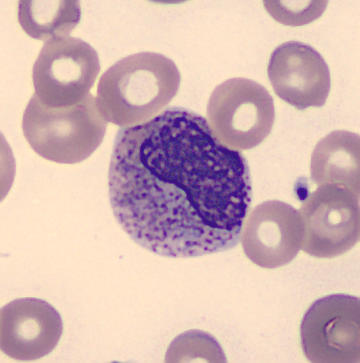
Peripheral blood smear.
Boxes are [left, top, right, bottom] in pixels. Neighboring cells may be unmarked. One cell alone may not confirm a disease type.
Metamyelocyte: [103, 106, 252, 260]